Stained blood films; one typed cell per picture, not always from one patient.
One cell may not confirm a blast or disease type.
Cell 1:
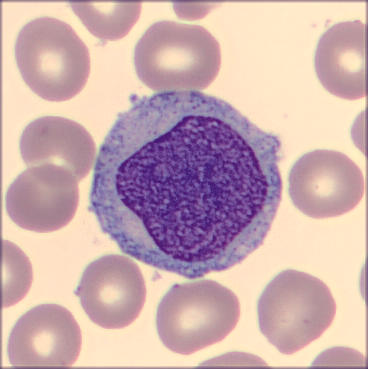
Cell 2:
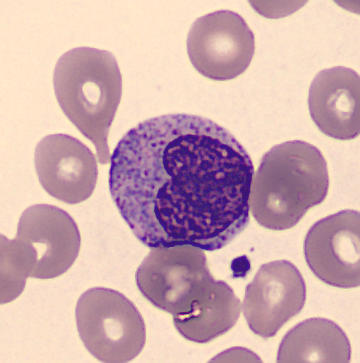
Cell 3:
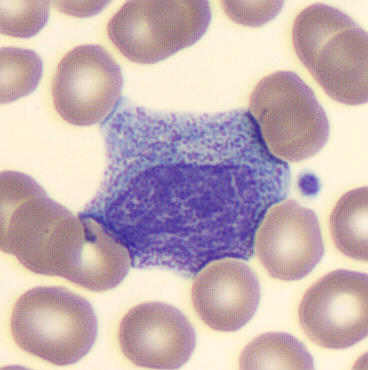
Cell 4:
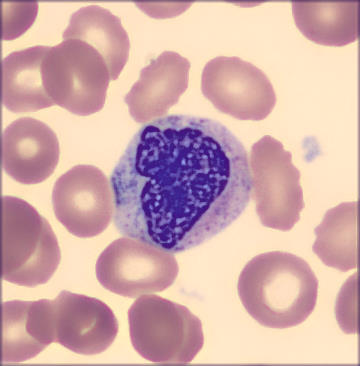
Cell 1: monoblast
Cell 2: metamyelocyte
Cell 3: promyelocyte
Cell 4: metamyelocyte